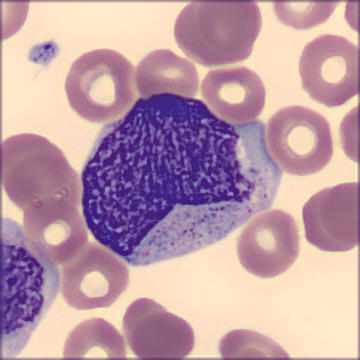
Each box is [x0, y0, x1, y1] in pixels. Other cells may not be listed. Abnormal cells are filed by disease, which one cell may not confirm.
Blood smear, cell morphology.
Acute promyelocytic leukemia (AML-M3) cell: [79, 94, 278, 270]